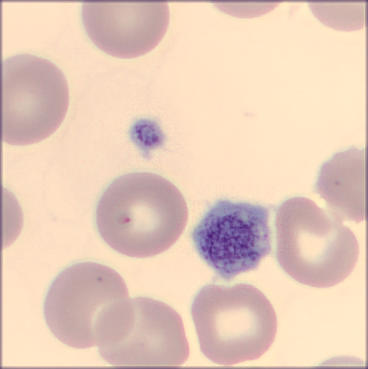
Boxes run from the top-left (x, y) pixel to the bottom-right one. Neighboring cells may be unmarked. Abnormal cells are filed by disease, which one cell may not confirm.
Microscope photo of a blood film.
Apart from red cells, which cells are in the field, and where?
Giant platelet: (190, 195) to (272, 278)